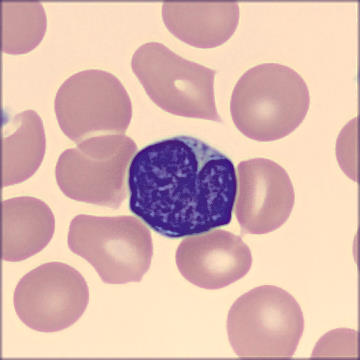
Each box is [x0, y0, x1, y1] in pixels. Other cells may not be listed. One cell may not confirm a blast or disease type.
Stained blood film.
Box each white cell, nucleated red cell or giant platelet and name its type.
Chronic lymphocytic leukemia cell: [127, 132, 237, 239]